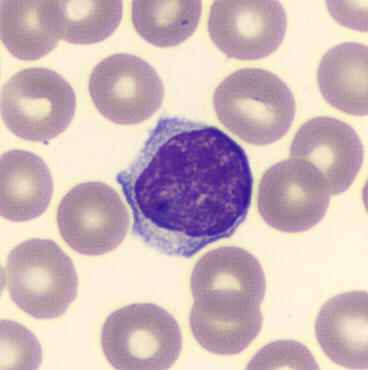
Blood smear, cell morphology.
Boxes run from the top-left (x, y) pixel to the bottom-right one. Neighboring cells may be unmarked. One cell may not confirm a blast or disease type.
Chronic lymphocytic leukemia cell: (115, 113) to (257, 261)